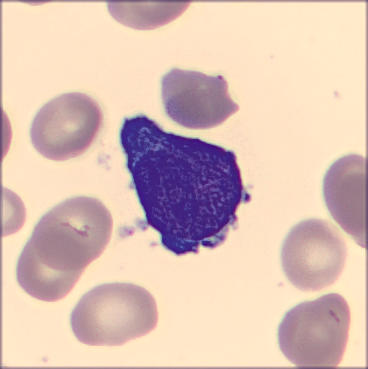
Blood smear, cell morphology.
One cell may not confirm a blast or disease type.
Classified as an acute promyelocytic leukemia (AML-M3) cell.